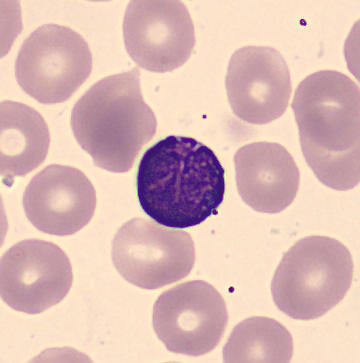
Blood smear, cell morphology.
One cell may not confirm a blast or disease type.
Follicular lymphoma cell.